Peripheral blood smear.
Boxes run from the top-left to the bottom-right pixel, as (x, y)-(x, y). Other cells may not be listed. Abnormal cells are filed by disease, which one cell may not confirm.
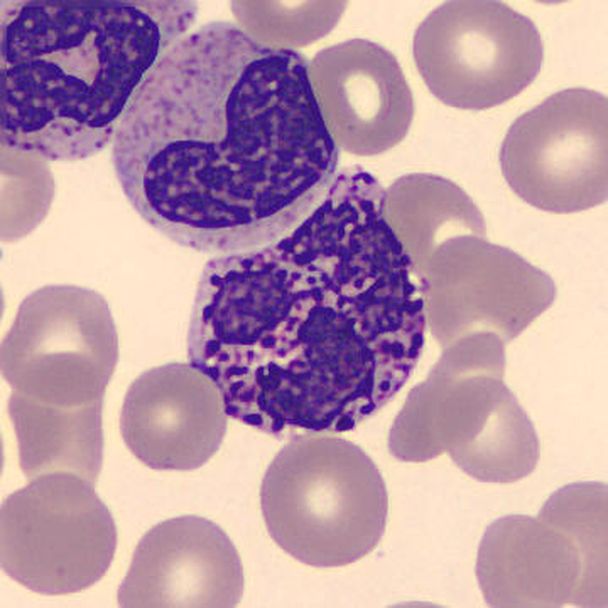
Metamyelocyte: (111, 19)-(341, 256)
Basophil: (178, 196)-(430, 460)